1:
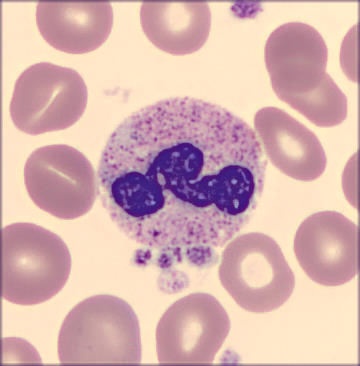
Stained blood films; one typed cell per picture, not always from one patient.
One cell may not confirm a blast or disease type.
Neutrophil.
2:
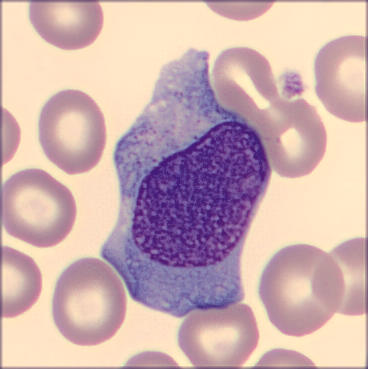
Hyperbasophilic/activated lymphocyte.
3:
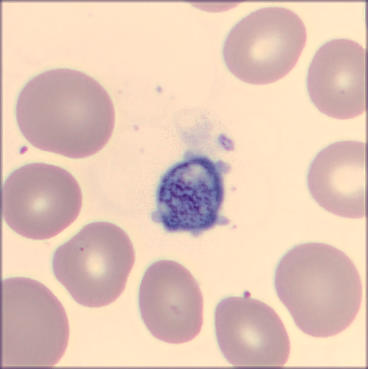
Giant platelet.
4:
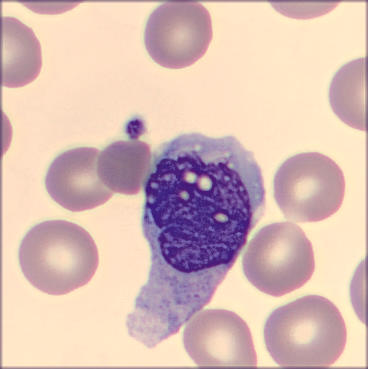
Monocyte.
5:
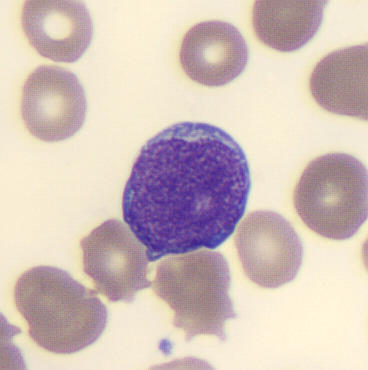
Undifferentiated blast.
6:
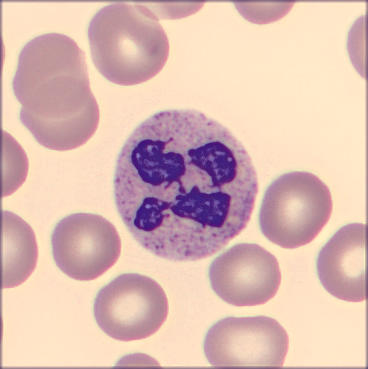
Neutrophil.